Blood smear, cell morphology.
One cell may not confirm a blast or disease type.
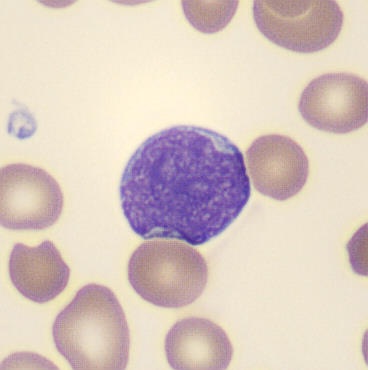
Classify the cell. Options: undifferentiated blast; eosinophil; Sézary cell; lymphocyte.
This is an undifferentiated blast.